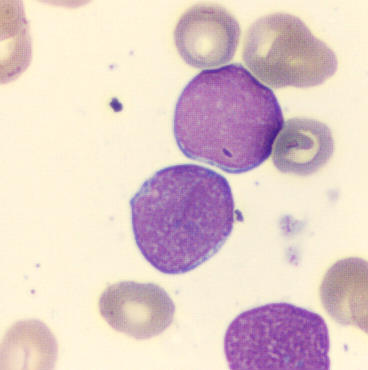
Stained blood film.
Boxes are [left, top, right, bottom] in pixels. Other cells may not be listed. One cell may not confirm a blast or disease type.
[127, 161, 238, 277]: lymphoblast
[171, 62, 283, 175]: lymphoblast